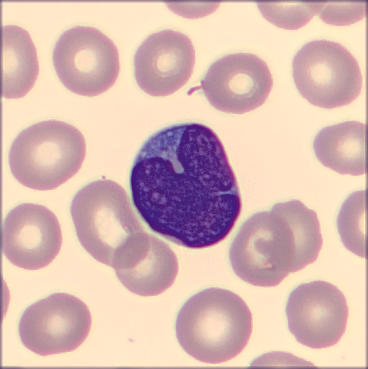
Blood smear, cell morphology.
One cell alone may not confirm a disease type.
Cell type: lymphoblast.